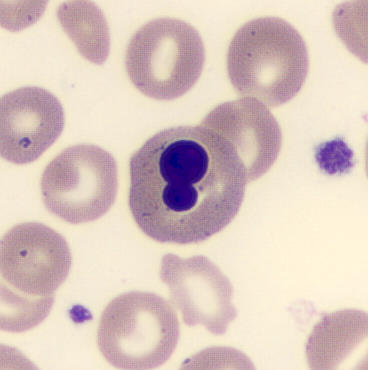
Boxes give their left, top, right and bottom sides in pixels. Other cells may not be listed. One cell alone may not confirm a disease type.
Blood smear, cell morphology.
Erythroblast: left=128, top=123, right=245, bottom=246